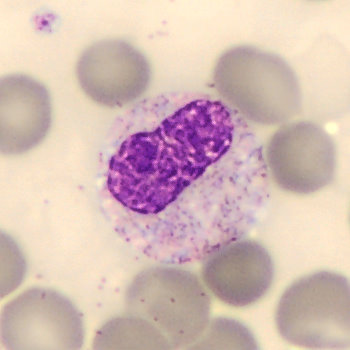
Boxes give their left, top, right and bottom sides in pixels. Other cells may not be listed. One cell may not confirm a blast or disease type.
Microscope photo of a blood film.
Metamyelocyte: left=96, top=85, right=267, bottom=266